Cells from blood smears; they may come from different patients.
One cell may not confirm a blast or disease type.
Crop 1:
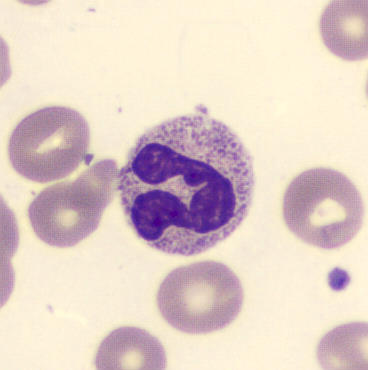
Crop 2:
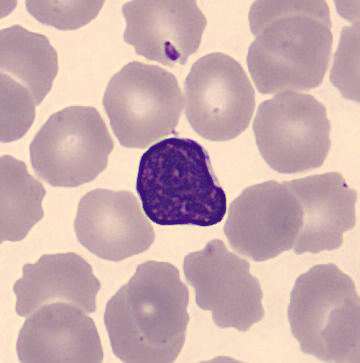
Crop 1: neutrophil
Crop 2: follicular lymphoma cell